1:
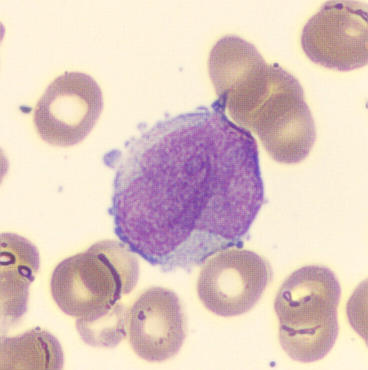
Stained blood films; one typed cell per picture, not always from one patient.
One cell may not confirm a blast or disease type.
Acute promyelocytic leukemia (AML-M3) cell.
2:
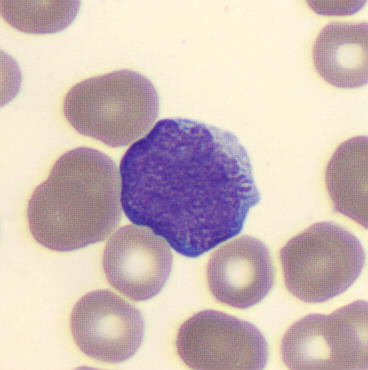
Undifferentiated blast.
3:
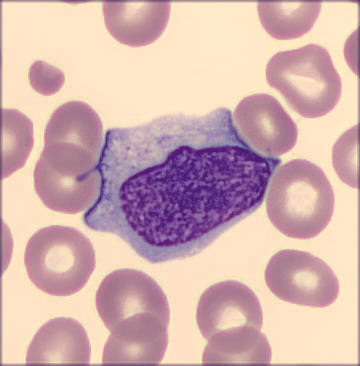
Hyperbasophilic/activated lymphocyte.
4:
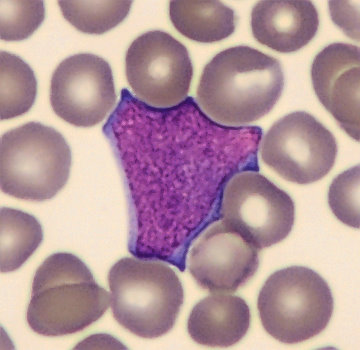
Undifferentiated blast.
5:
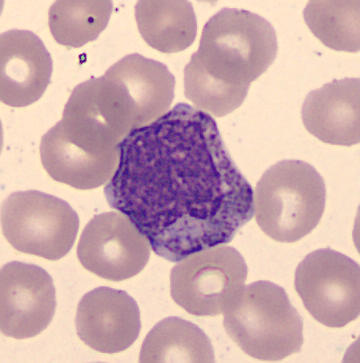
Myelocyte.
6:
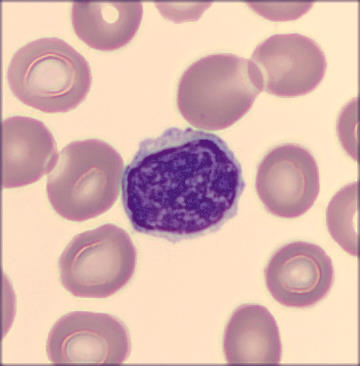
Chronic lymphocytic leukemia cell.